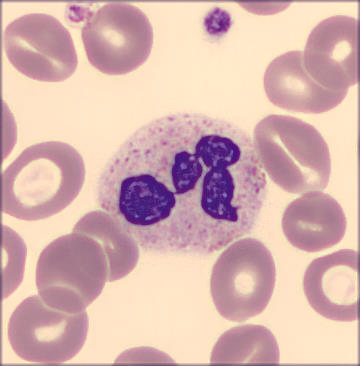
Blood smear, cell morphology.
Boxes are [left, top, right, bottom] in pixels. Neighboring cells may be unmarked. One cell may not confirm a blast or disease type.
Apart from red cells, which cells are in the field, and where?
Neutrophil: [96, 109, 268, 259]